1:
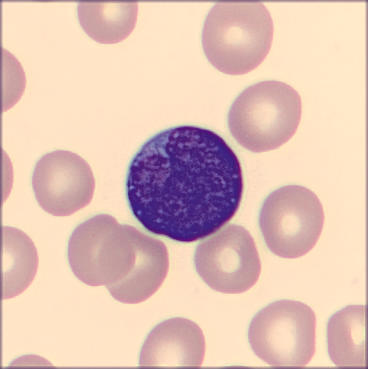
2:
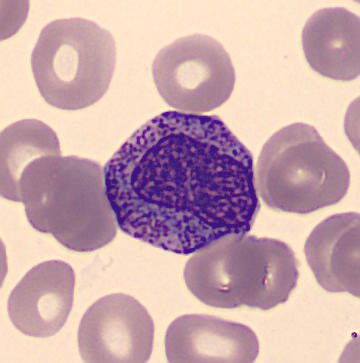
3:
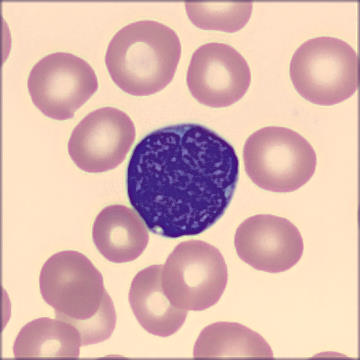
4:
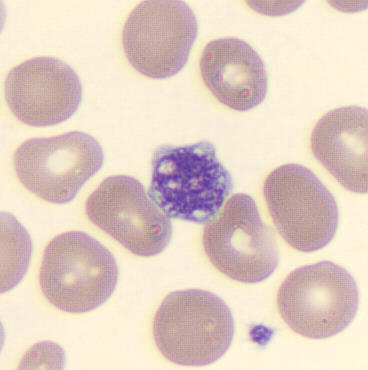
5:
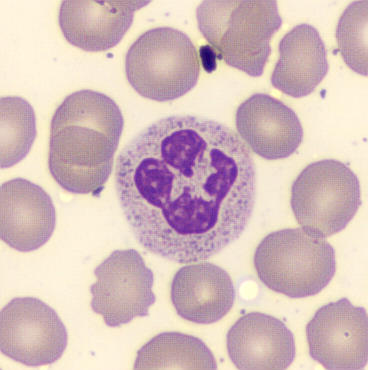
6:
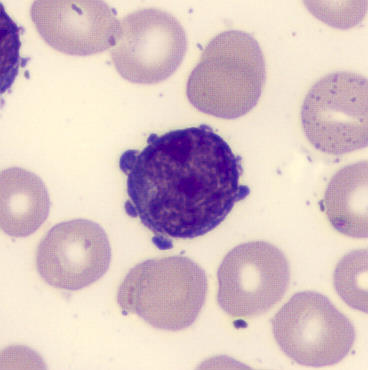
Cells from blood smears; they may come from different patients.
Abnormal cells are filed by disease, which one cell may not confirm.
1: lymphoblast
2: myelocyte
3: undifferentiated blast
4: giant platelet
5: neutrophil
6: lymphoblast